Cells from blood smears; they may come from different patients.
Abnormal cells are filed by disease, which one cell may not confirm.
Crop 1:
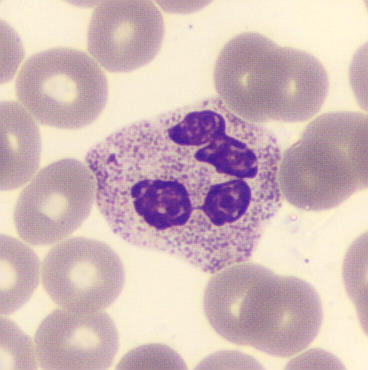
Neutrophil.
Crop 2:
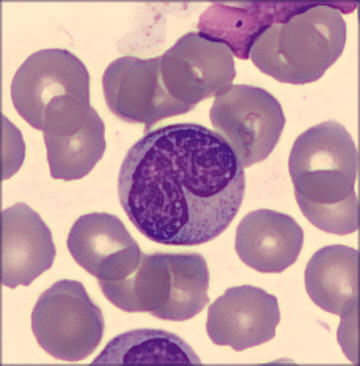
Metamyelocyte.
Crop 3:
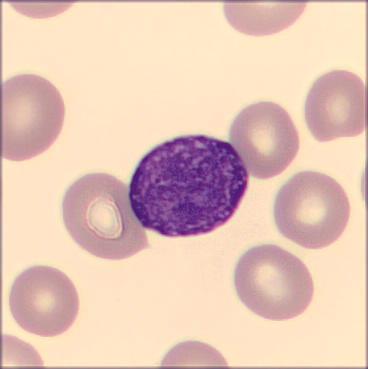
Lymphoblast.